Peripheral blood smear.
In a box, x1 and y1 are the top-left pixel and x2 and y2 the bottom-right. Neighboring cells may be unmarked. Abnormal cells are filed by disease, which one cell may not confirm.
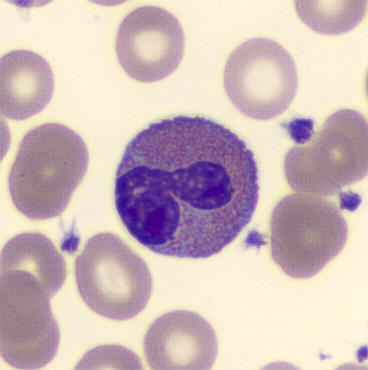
x1=0 y1=0 x2=69 y2=9: eosinophil
x1=111 y1=111 x2=262 y2=262: eosinophil